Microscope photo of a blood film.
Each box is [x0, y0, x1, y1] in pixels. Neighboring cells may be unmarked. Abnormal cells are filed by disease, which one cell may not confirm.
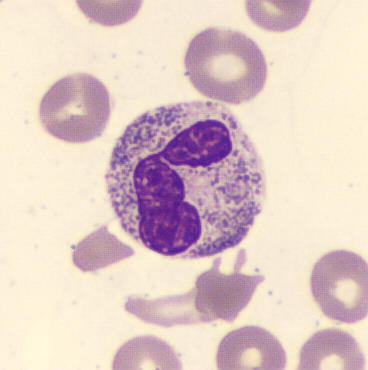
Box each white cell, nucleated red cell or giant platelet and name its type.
Neutrophil: [103, 98, 268, 261]